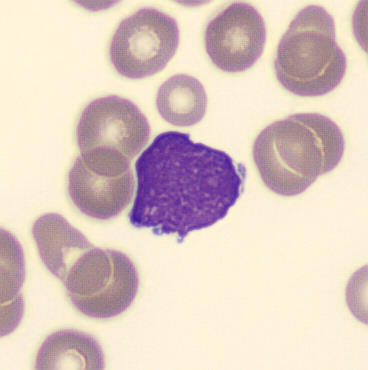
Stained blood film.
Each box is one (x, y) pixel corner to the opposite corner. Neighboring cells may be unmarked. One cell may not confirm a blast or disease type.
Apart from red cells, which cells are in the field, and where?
Lymphoblast: (127, 128) to (246, 243)